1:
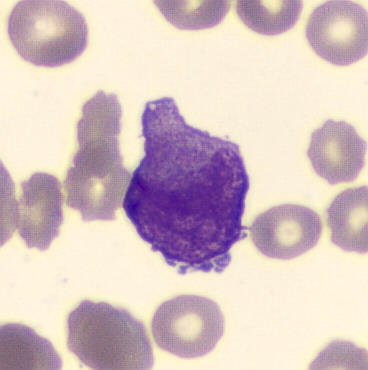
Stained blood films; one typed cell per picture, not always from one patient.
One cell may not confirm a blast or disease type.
Acute promyelocytic leukemia (AML-M3) cell.
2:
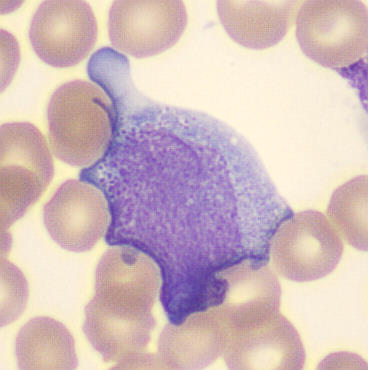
Monoblast.
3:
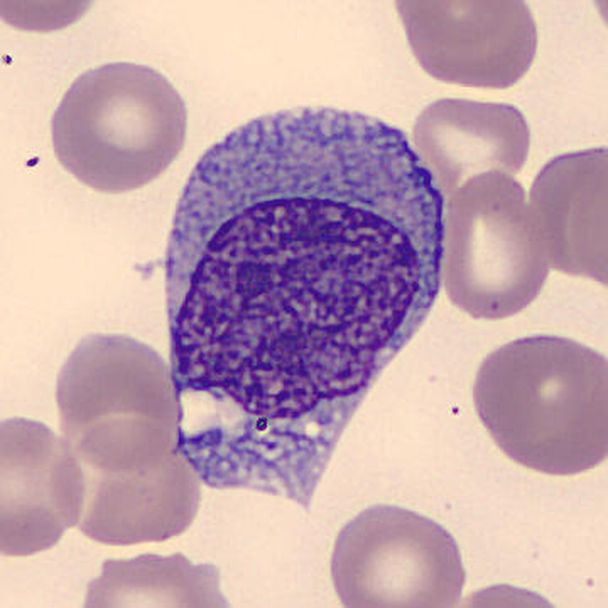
Monoblast.
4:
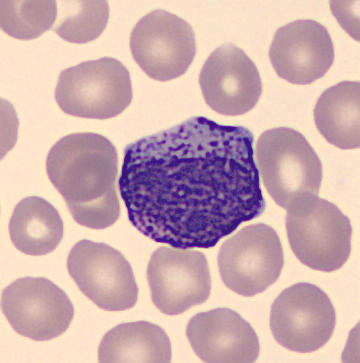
Myelocyte.
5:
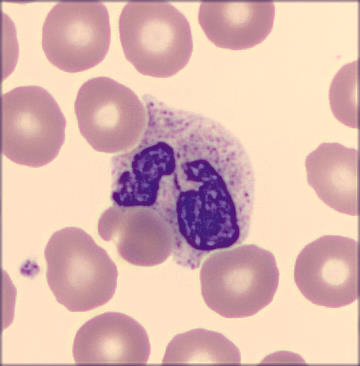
Neutrophil.
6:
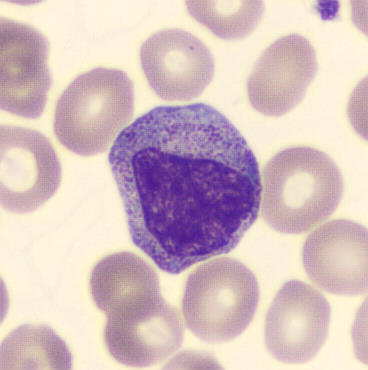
Myelocyte.
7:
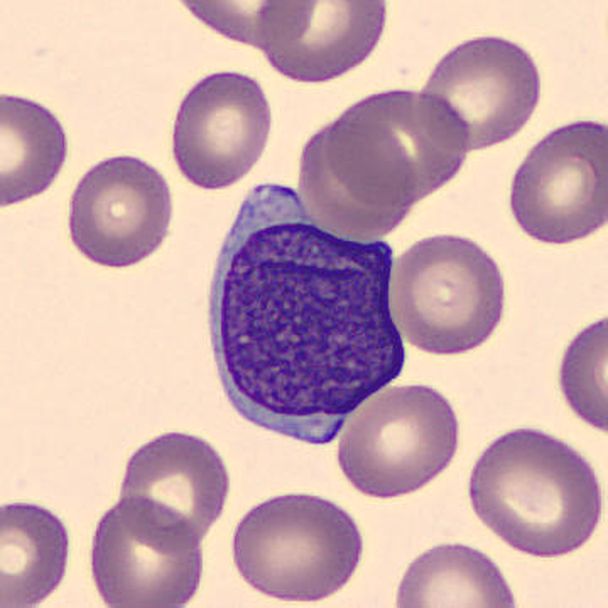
Myeloblast.
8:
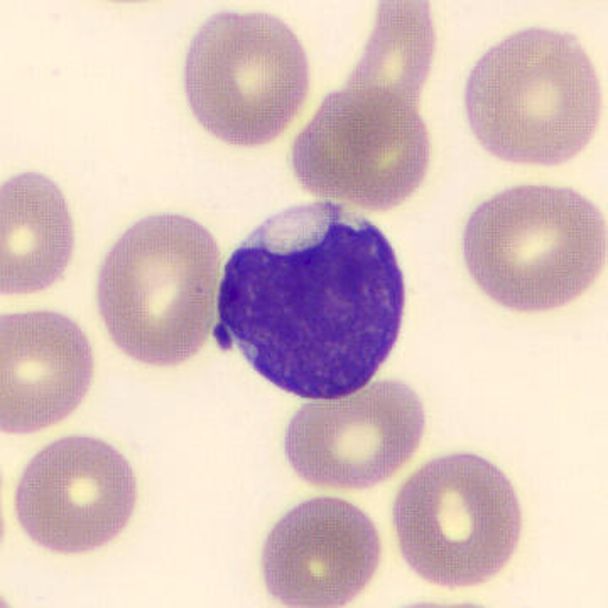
Myeloblast.